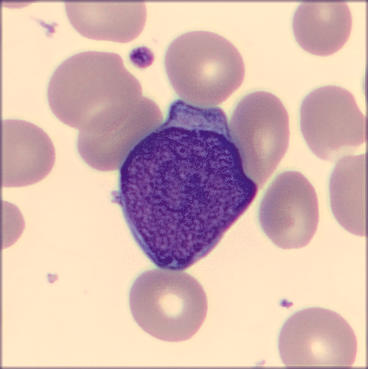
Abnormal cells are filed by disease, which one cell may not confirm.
Microscope photo of a blood film.
This is a myeloblast.